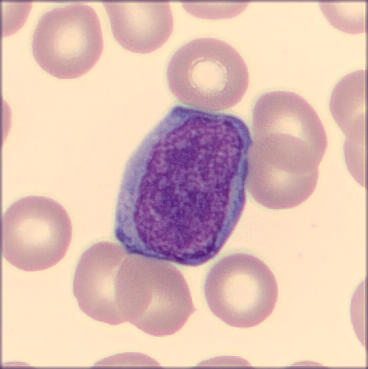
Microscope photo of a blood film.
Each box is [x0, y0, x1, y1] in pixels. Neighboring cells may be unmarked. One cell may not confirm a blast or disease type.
[112, 104, 252, 268]: hyperbasophilic/activated lymphocyte